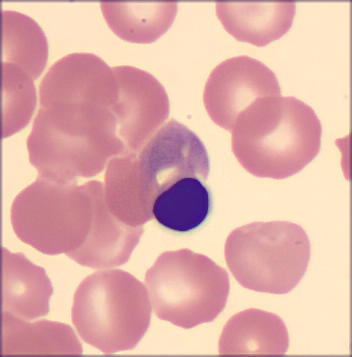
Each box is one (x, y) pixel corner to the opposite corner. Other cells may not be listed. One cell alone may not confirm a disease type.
Stained blood film.
Erythroblast: (138, 120) to (212, 232)